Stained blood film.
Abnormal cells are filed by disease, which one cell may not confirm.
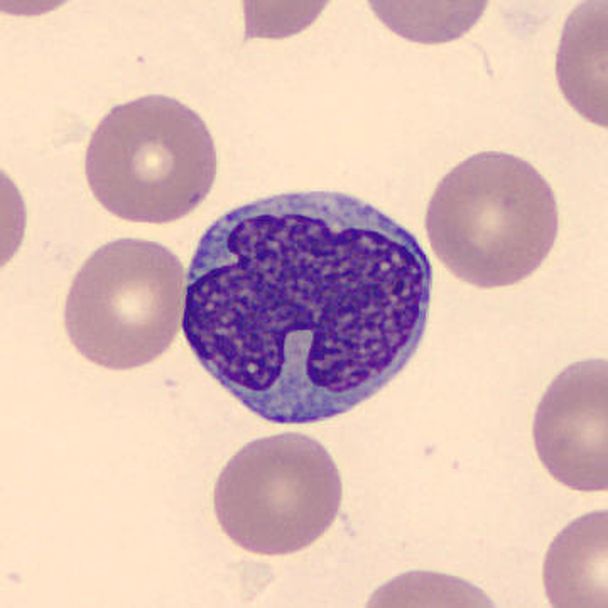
Cell type: monoblast.